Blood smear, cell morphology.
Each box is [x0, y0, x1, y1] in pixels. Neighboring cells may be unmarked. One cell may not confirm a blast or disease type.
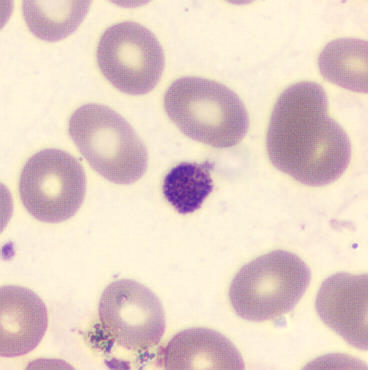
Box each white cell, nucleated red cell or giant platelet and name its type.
Giant platelet: [157, 147, 208, 210]